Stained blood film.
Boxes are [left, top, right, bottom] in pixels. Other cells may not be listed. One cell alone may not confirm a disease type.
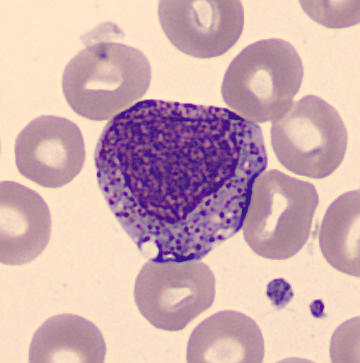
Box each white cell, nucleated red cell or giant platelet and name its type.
Promyelocyte: [92, 94, 265, 264]